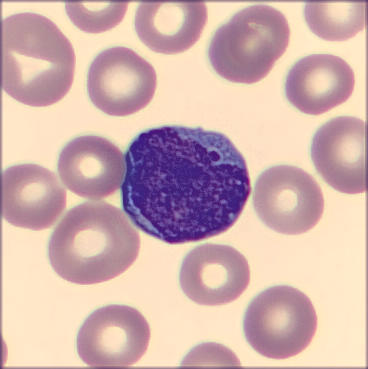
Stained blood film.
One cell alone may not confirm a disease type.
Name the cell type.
Undifferentiated blast.